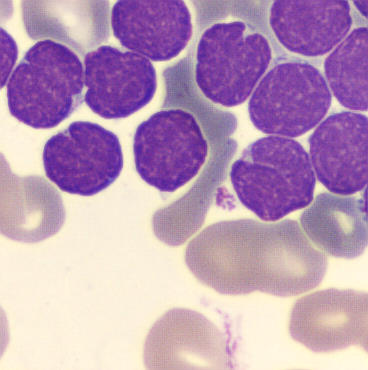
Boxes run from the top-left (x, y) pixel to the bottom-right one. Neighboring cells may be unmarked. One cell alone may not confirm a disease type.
Microscope photo of a blood film.
Follicular lymphoma cell: (4, 27) to (96, 112)
Follicular lymphoma cell: (11, 100) to (130, 194)
Follicular lymphoma cell: (131, 103) to (235, 239)
Follicular lymphoma cell: (195, 1) to (272, 107)
Follicular lymphoma cell: (233, 133) to (303, 217)
Follicular lymphoma cell: (243, 60) to (311, 135)
Follicular lymphoma cell: (330, 121) to (366, 200)
7 cells are marked: follicular lymphoma cell (7).